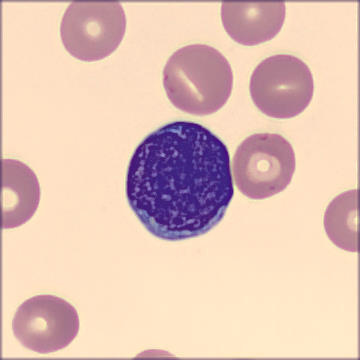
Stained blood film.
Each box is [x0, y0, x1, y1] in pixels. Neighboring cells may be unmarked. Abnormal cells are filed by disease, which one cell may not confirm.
[125, 118, 235, 243]: lymphoblast